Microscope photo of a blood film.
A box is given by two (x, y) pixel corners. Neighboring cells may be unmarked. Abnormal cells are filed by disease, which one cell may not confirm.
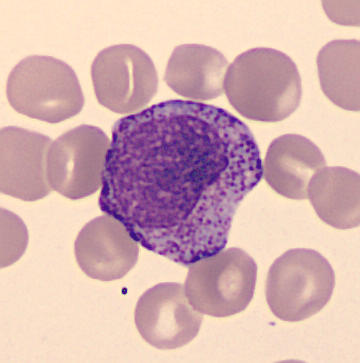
Promyelocyte: (96, 98)-(261, 266)